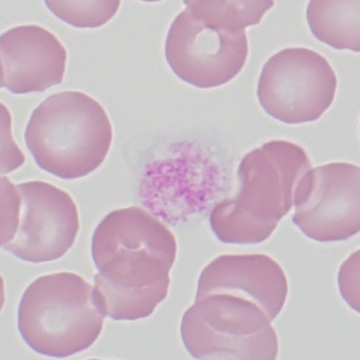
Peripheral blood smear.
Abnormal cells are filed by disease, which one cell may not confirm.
Classified as a giant platelet.